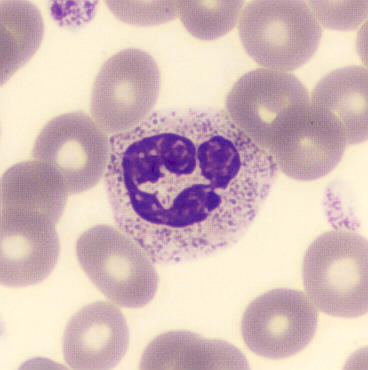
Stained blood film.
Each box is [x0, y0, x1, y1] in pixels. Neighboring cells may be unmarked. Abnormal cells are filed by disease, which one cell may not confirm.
[103, 104, 277, 266]: neutrophil